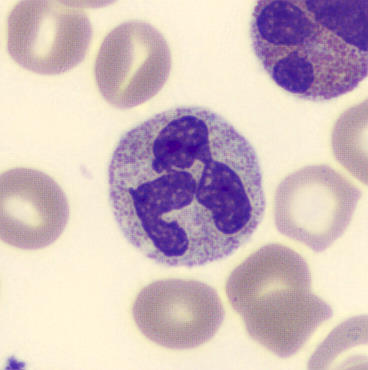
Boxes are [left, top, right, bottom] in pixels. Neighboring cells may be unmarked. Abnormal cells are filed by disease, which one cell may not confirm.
Microscope photo of a blood film.
Neutrophil: [105, 104, 268, 270]